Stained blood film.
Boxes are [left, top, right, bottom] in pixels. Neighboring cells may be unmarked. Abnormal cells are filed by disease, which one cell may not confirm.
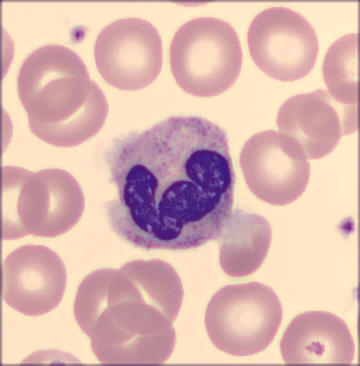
[106, 114, 237, 254]: neutrophil